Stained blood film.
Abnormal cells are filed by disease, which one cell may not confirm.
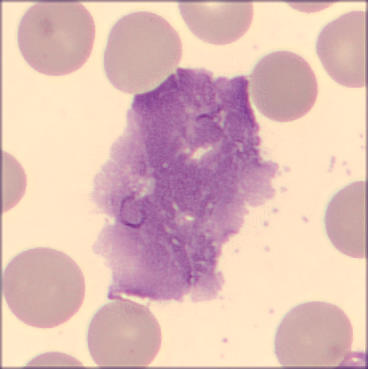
Lysed cell.